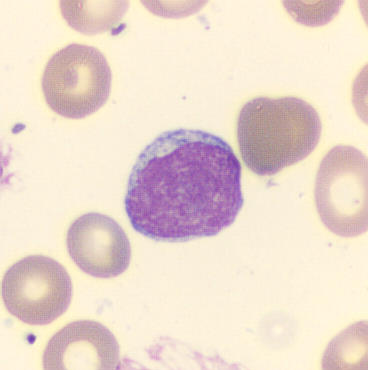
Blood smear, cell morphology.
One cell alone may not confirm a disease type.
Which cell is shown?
The cell is a lymphoblast.